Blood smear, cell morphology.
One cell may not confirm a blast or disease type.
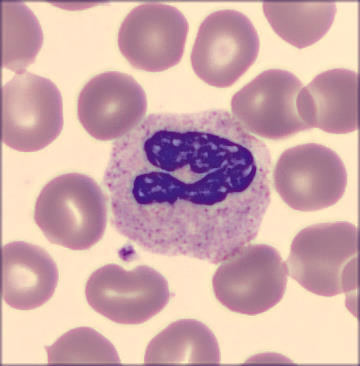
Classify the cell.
The cell is a neutrophil.